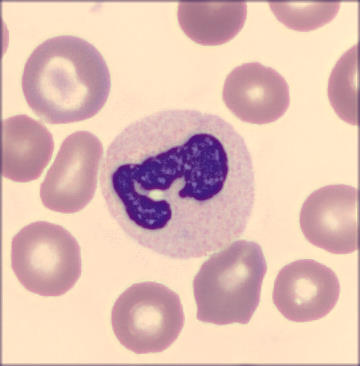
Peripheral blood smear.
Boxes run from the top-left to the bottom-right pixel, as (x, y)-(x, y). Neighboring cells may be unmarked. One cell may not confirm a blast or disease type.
Neutrophil: (100, 106)-(255, 260)